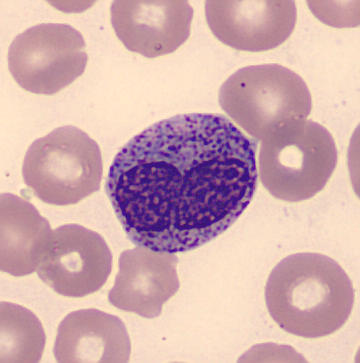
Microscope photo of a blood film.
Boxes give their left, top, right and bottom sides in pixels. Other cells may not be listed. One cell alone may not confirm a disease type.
left=104, top=112, right=259, bottom=256: metamyelocyte